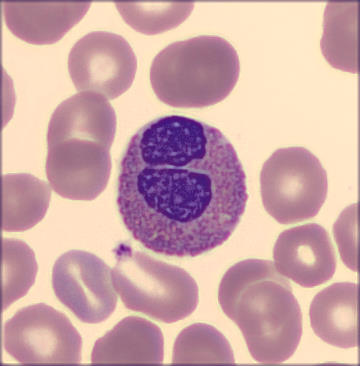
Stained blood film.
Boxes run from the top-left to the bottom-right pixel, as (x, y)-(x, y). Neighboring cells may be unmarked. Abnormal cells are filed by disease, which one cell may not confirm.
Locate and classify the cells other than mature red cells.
Eosinophil: (114, 114)-(250, 259)